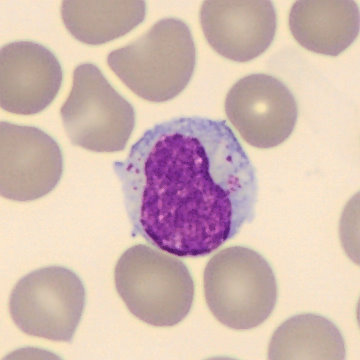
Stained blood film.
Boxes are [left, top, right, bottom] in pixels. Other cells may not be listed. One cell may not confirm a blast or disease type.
Chronic lymphocytic leukemia cell: [113, 113, 260, 261]